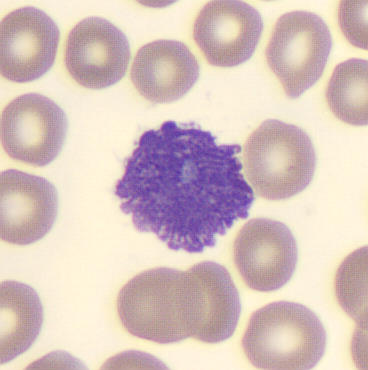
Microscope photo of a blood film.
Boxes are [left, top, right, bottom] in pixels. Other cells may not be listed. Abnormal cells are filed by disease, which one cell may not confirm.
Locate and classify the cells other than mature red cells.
Lysed cell: [112, 118, 256, 256]